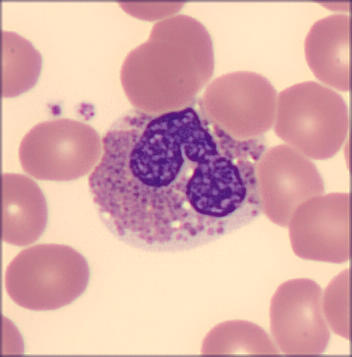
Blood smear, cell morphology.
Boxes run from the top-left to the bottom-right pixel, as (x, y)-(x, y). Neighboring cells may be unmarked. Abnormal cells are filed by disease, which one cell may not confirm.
Eosinophil: (88, 97)-(265, 254)